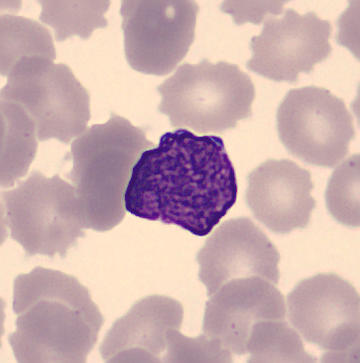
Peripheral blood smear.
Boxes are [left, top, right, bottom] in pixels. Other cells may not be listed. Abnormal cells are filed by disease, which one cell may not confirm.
[124, 126, 238, 236]: follicular lymphoma cell